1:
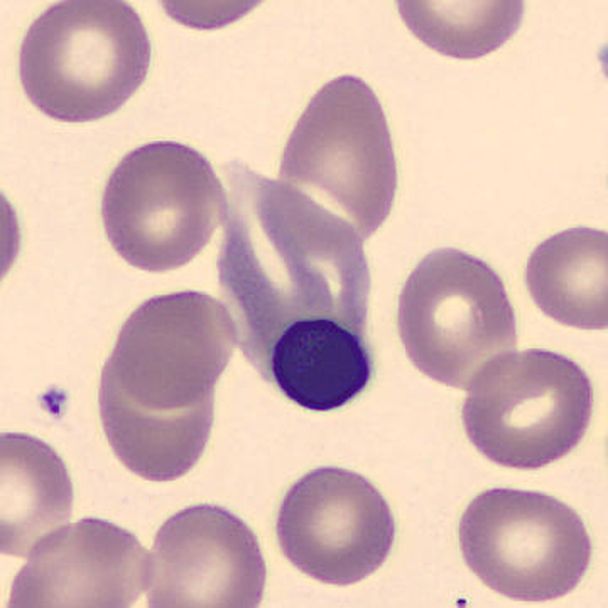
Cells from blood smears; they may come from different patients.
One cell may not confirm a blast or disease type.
Erythroblast.
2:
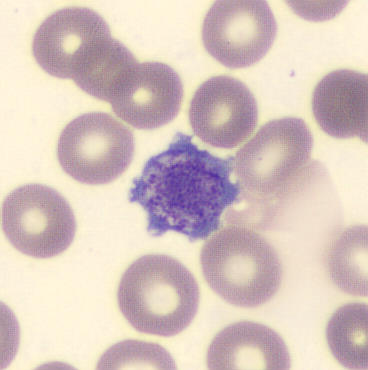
Giant platelet.
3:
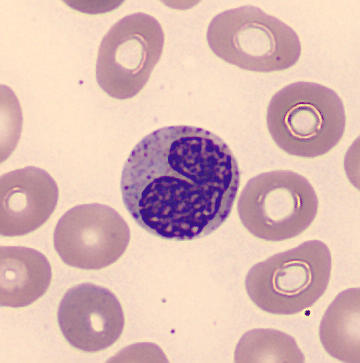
Metamyelocyte.